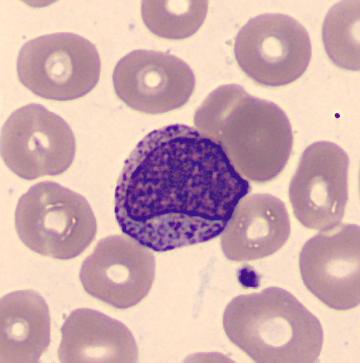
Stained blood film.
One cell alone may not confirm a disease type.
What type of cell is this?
The cell is a myelocyte.